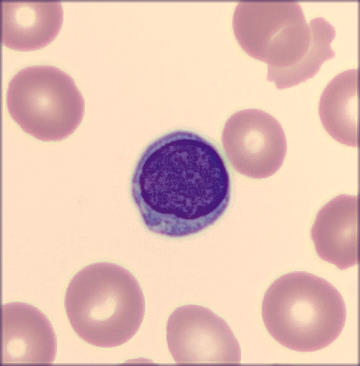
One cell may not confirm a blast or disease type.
Blood smear, cell morphology.
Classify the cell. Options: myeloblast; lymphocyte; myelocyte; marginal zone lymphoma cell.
Lymphocyte.